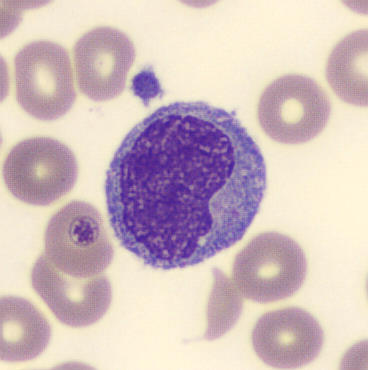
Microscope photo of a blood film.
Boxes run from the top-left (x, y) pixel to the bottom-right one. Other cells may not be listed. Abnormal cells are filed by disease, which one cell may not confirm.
Monocyte: (101, 100) to (270, 271)